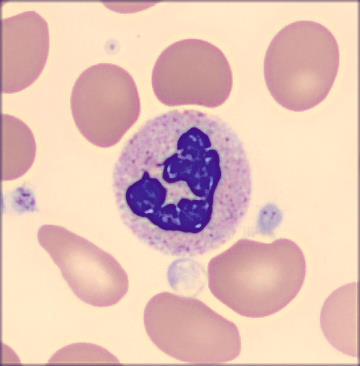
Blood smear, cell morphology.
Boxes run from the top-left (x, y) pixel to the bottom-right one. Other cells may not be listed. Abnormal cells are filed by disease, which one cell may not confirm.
Neutrophil: (112, 105) to (251, 257)